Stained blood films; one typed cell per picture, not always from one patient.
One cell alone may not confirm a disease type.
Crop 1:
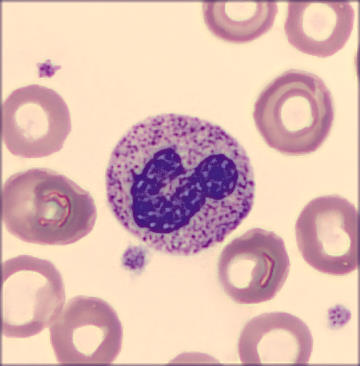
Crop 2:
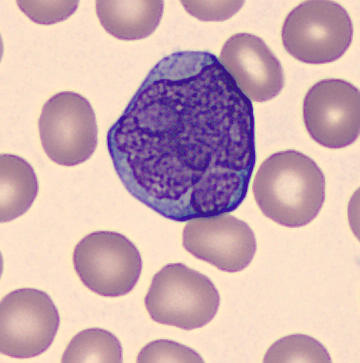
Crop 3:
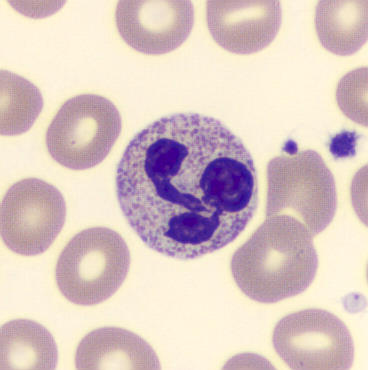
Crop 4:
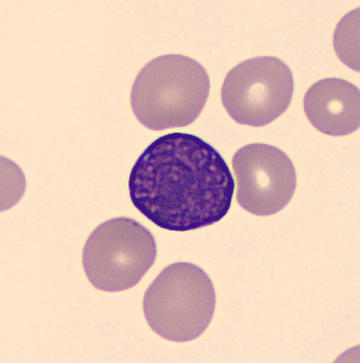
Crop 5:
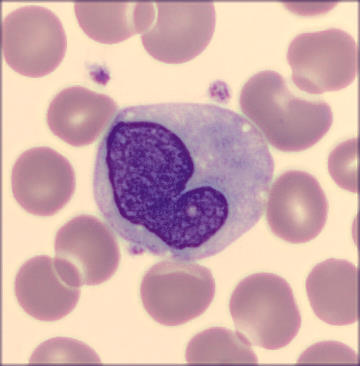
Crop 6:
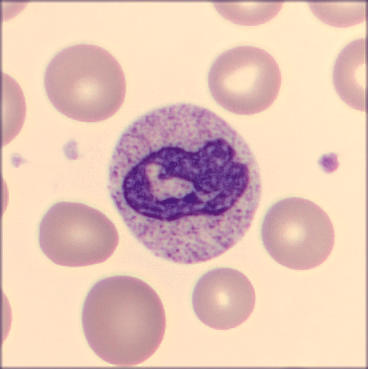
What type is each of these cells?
Crop 1: neutrophil
Crop 2: lymphoblast
Crop 3: neutrophil
Crop 4: lymphoblast
Crop 5: monocyte
Crop 6: neutrophil